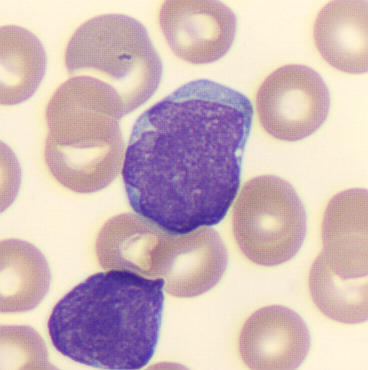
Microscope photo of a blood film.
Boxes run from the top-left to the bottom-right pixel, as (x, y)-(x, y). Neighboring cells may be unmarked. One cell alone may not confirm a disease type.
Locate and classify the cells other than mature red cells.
Lymphoblast: (47, 266)-(167, 370)
Lymphoblast: (119, 78)-(257, 240)